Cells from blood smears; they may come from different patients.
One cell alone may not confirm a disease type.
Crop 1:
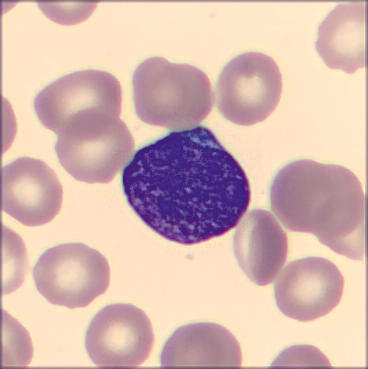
Lymphoblast.
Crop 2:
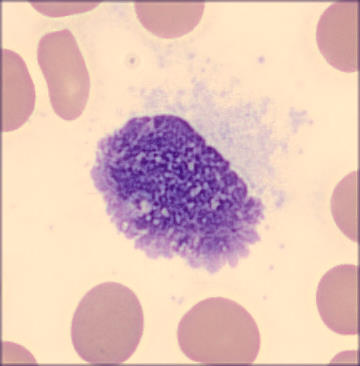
Lysed cell.
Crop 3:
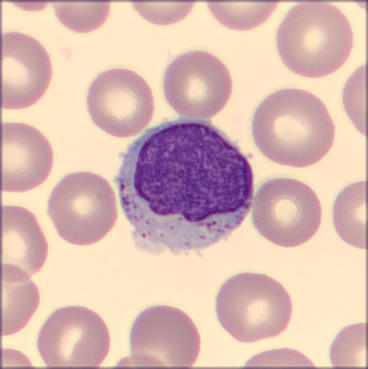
Chronic lymphocytic leukemia cell.
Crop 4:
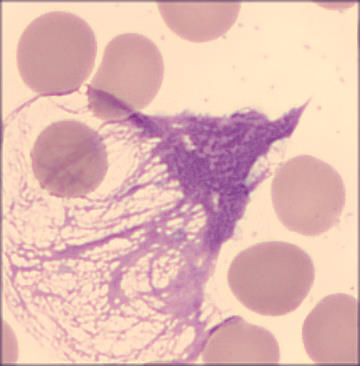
Lysed cell.
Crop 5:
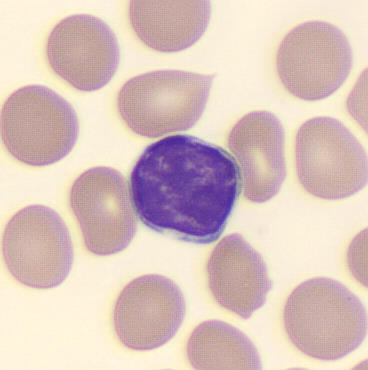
Chronic lymphocytic leukemia cell.
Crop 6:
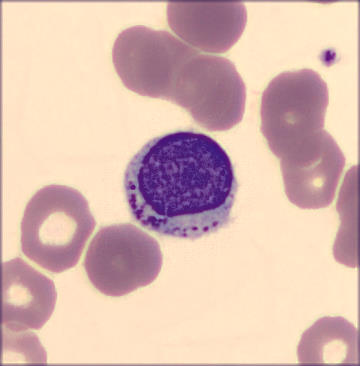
Large granular lymphocyte.
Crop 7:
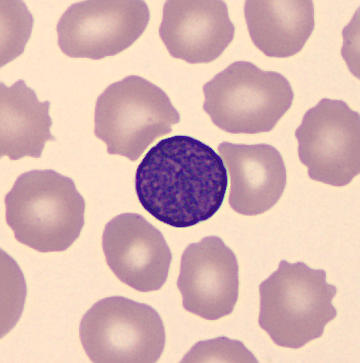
Follicular lymphoma cell.
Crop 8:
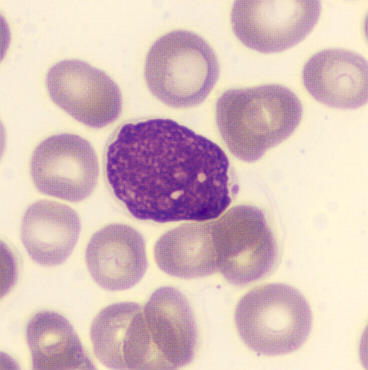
Lymphoblast.